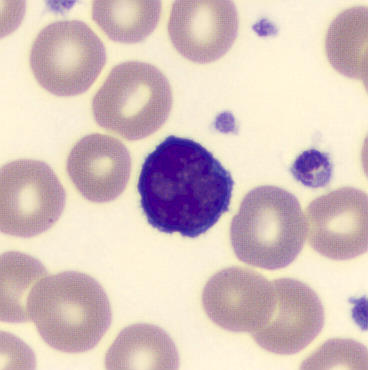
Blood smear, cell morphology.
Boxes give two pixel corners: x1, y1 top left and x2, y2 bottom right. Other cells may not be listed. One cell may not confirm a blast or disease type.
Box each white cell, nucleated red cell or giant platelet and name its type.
Lymphocyte: x1=135 y1=134 x2=235 y2=240